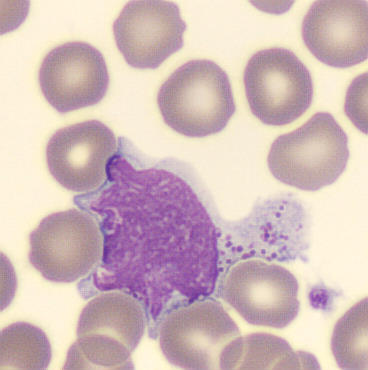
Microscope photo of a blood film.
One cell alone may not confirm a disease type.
This is a large granular lymphocyte.